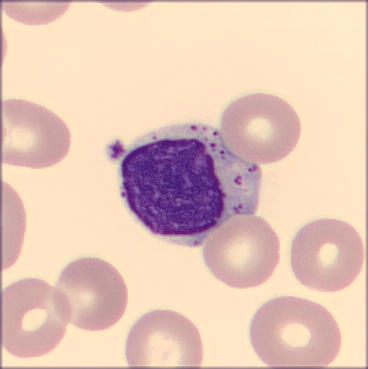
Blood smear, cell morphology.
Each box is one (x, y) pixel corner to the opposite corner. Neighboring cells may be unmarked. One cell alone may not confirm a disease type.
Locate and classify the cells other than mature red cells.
Large granular lymphocyte: (118, 120) to (260, 249)